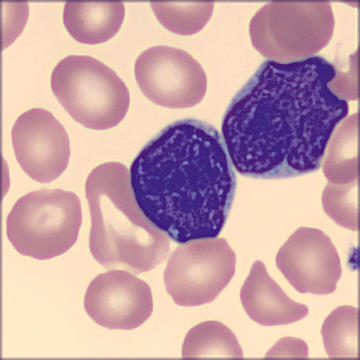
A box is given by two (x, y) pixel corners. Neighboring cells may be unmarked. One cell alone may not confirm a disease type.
Microscope photo of a blood film.
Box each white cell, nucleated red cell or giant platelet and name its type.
Undifferentiated blast: (127, 116)-(238, 243)
Undifferentiated blast: (221, 55)-(348, 180)